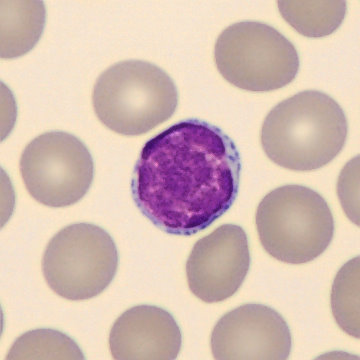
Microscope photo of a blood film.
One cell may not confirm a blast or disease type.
Chronic lymphocytic leukemia cell.